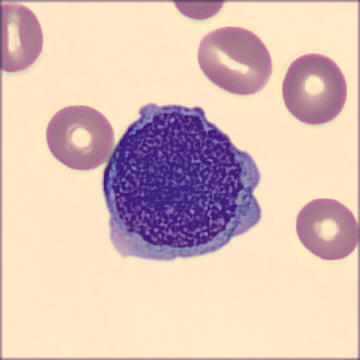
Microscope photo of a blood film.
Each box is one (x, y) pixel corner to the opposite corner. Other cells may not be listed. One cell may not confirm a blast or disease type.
Acute promyelocytic leukemia (AML-M3) cell: (101, 102) to (262, 262)